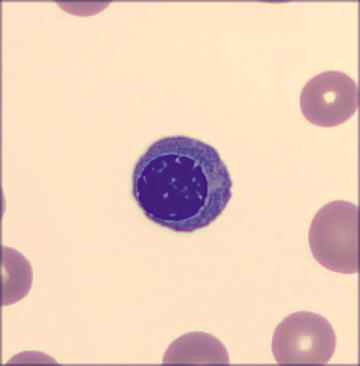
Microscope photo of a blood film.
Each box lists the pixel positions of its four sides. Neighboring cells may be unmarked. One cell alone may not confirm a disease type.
left=130, top=133, right=233, bottom=235: erythroblast